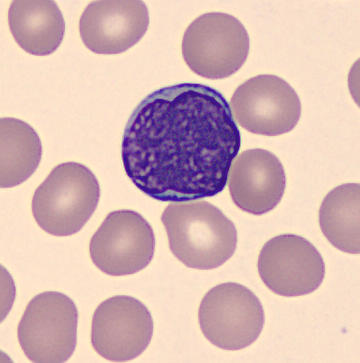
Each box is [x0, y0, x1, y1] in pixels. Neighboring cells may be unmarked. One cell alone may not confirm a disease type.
Microscope photo of a blood film.
Lymphoblast: [120, 80, 240, 203]